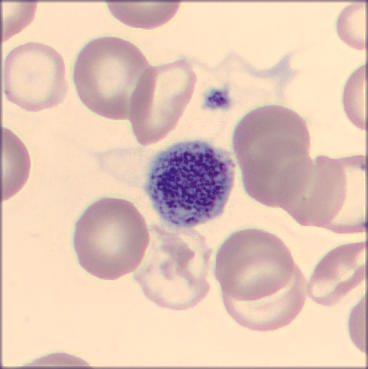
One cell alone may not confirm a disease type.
Blood smear, cell morphology.
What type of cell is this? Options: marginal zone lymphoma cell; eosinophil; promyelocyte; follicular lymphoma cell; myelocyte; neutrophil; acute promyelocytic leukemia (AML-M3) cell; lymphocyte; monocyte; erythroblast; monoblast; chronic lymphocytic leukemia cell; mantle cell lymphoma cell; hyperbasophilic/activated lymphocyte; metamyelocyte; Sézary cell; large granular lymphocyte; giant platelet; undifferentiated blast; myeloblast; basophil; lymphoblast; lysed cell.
This is a giant platelet.